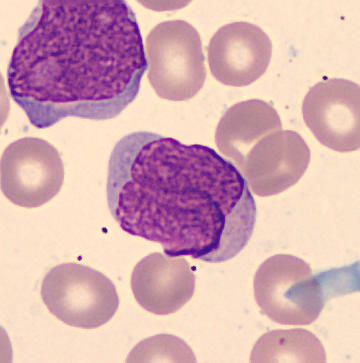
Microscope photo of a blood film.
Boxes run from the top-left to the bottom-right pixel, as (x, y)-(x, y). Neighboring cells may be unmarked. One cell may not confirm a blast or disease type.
(0, 0)-(133, 122): myeloblast
(104, 130)-(255, 262): myeloblast